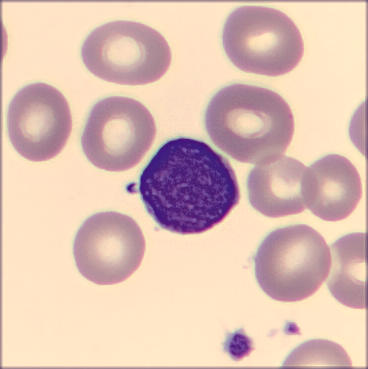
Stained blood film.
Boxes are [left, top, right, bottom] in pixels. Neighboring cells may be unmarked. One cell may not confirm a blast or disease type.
Lymphoblast: [140, 134, 238, 236]